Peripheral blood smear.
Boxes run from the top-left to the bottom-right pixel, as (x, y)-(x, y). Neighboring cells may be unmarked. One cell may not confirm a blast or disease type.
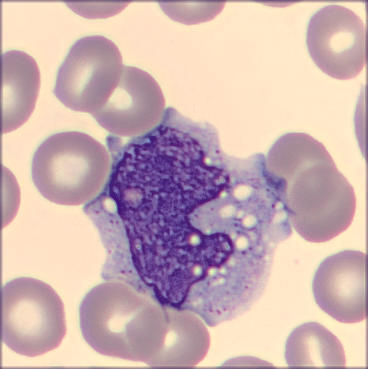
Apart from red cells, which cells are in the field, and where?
Monocyte: (84, 106)-(287, 328)